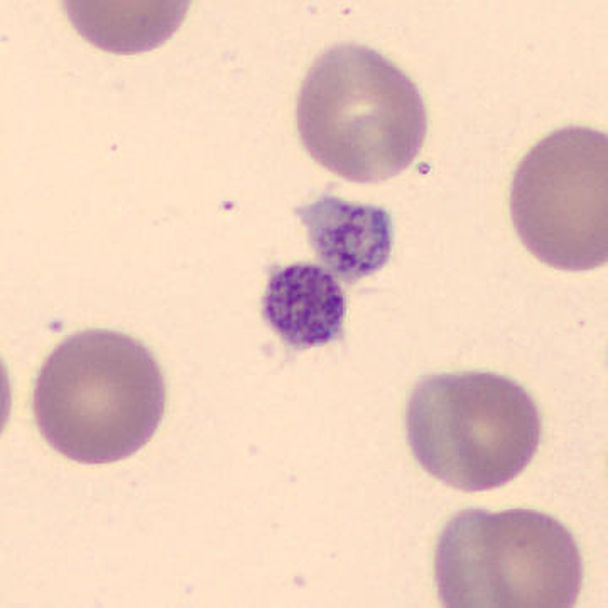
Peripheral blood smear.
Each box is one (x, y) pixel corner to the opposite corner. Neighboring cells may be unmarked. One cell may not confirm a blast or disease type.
(244, 241) to (356, 369): giant platelet